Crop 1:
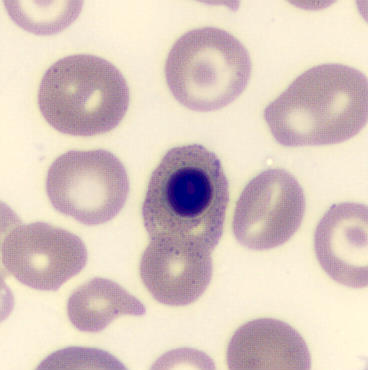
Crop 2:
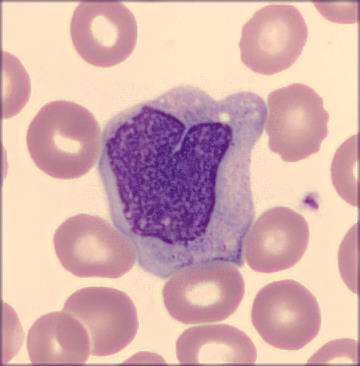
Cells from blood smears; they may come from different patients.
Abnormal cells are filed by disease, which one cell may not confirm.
Crop 1: erythroblast
Crop 2: monocyte